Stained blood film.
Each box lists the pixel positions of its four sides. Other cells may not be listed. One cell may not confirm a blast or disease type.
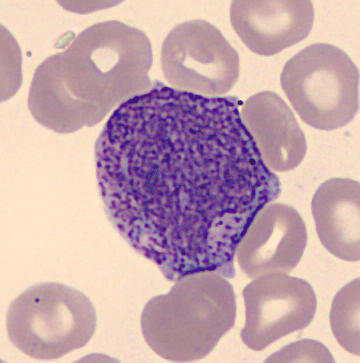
left=92, top=77, right=277, bottom=285: promyelocyte